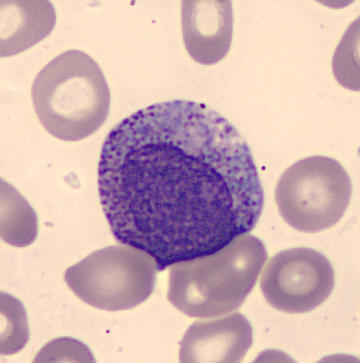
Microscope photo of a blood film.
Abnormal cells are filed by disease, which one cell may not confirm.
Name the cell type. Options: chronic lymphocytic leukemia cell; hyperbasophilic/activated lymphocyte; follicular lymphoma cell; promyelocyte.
Promyelocyte.